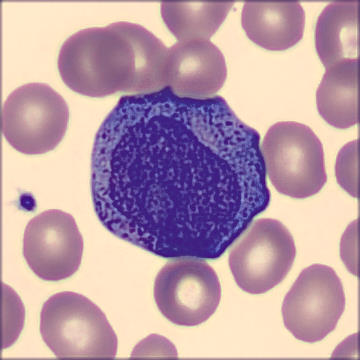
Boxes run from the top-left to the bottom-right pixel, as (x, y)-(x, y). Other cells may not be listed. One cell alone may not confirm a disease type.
Stained blood film.
Acute promyelocytic leukemia (AML-M3) cell: (85, 82)-(271, 261)